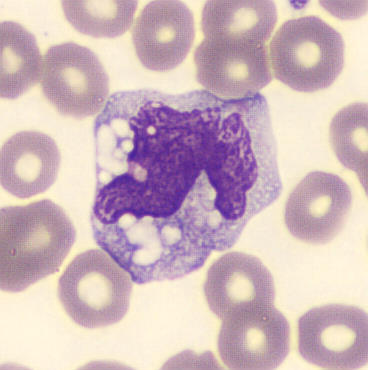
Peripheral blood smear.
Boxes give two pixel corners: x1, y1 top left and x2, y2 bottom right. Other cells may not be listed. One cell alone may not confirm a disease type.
Monocyte: x1=94 y1=84 x2=278 y2=285